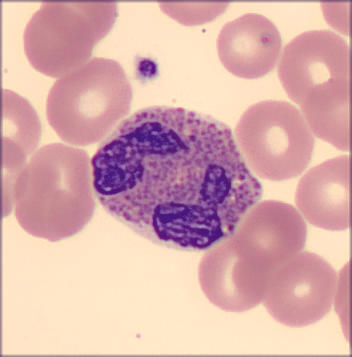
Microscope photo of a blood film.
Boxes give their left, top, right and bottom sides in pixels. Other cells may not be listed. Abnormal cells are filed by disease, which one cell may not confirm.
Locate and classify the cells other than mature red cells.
Eosinophil: left=91, top=102, right=257, bottom=251